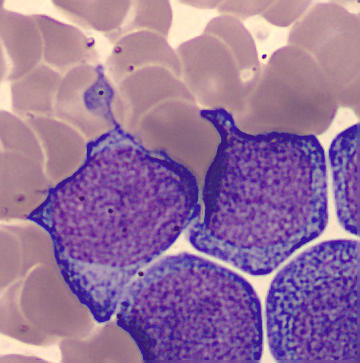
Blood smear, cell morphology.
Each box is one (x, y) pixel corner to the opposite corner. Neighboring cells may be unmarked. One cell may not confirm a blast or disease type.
Monoblast: (38, 131) to (194, 320)
Monoblast: (194, 117) to (329, 275)
Monoblast: (326, 117) to (360, 241)
3 cells are marked: monoblast (3).